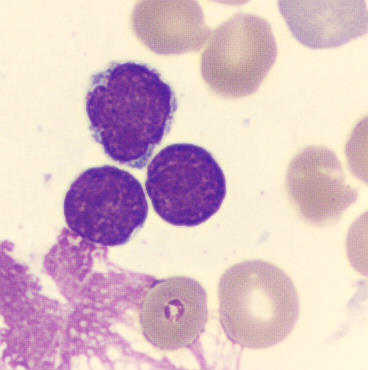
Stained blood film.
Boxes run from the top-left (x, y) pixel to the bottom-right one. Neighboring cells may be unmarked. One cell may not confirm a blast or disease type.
Lysed cell or monocyte (labeled differently on repeated readings): (0, 271) to (171, 363)
Follicular lymphoma cell: (59, 162) to (148, 249)
Follicular lymphoma cell: (84, 59) to (178, 168)
Follicular lymphoma cell: (144, 141) to (230, 228)
4 cells are marked: follicular lymphoma cell (3) and lysed cell or monocyte (labeled differently on repeated readings) (1).